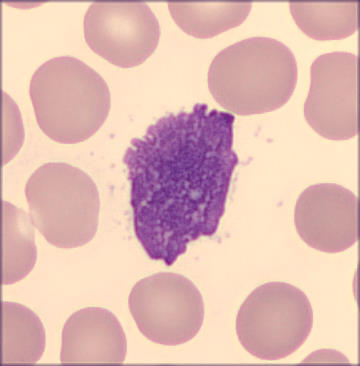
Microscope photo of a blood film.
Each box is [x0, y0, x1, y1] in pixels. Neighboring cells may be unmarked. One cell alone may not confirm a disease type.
Lysed cell: [122, 104, 239, 264]